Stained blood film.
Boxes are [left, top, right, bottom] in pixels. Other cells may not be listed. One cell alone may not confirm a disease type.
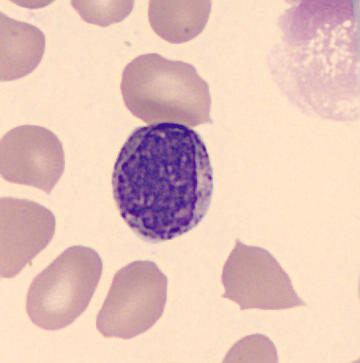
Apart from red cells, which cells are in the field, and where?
Myelocyte: [111, 120, 215, 245]